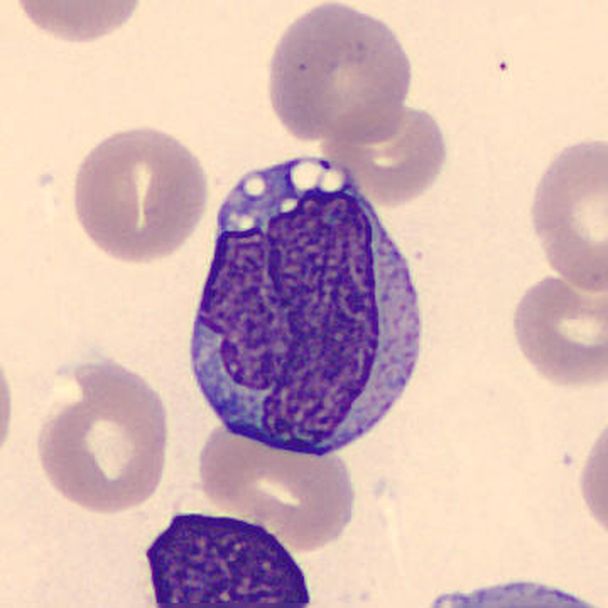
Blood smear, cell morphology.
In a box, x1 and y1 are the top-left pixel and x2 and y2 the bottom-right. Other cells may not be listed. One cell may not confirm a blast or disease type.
x1=186 y1=156 x2=425 y2=458: monoblast